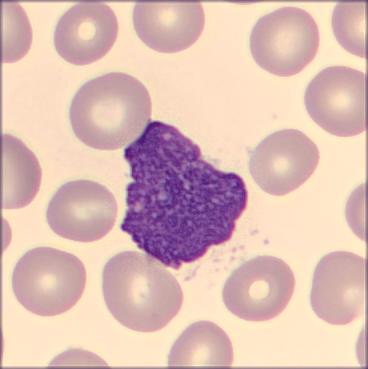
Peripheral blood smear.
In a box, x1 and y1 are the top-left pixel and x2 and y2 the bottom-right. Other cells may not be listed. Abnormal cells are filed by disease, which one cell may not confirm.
x1=119 y1=117 x2=247 y2=277: lysed cell